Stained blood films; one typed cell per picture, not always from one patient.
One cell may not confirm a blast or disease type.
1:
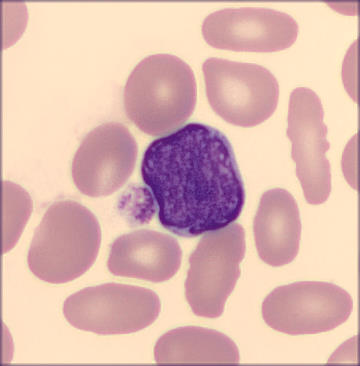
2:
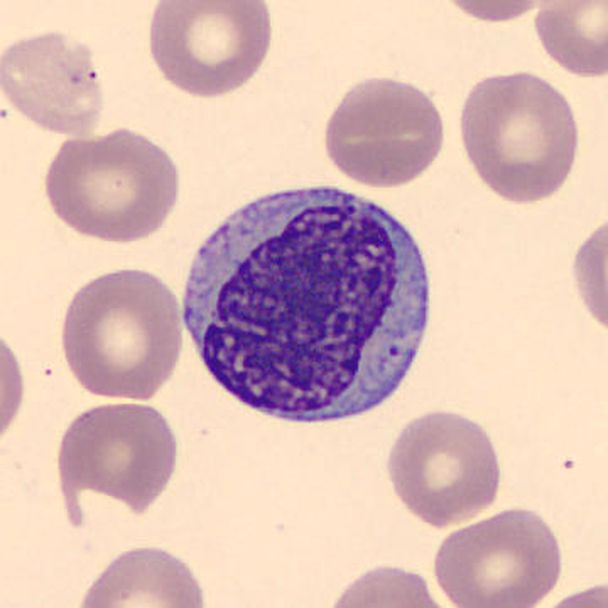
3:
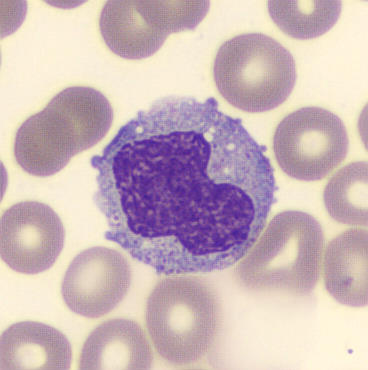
1: lymphoblast
2: monoblast
3: monocyte